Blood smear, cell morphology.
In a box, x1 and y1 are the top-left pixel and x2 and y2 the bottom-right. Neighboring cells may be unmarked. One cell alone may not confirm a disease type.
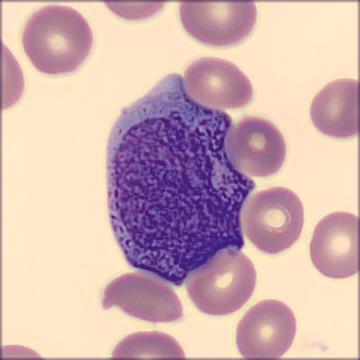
x1=101 y1=75 x2=253 y2=289: acute promyelocytic leukemia (AML-M3) cell